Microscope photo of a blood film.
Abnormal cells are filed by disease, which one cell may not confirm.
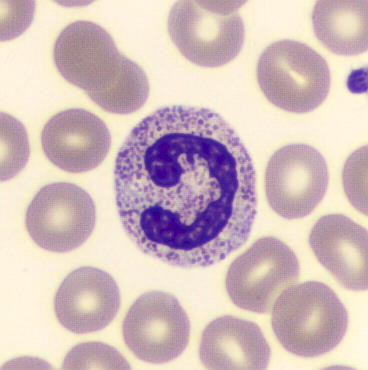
Neutrophil.